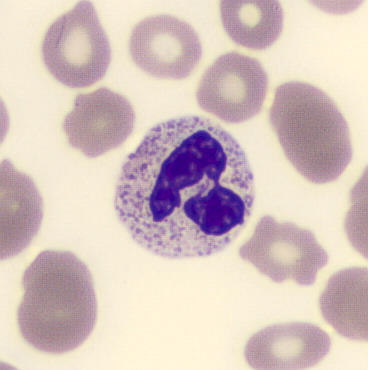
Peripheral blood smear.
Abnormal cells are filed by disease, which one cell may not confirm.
Cell type: neutrophil.